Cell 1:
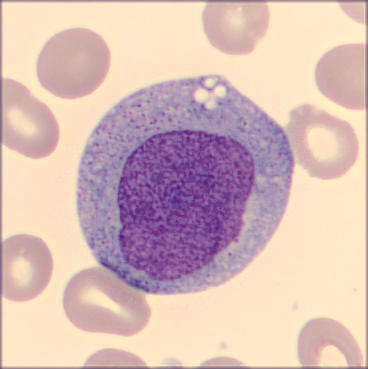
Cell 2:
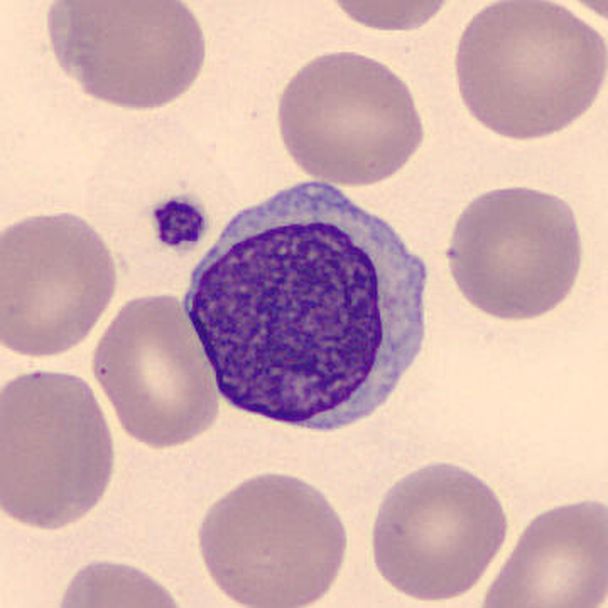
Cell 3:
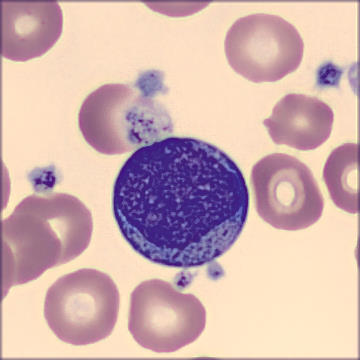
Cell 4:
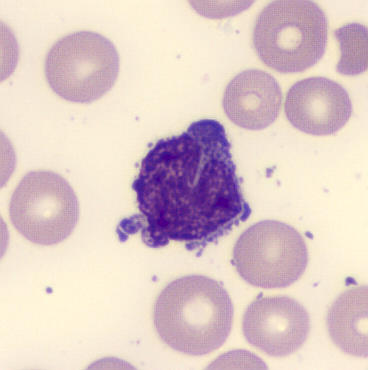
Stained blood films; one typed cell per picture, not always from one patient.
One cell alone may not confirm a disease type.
Cell 1: monoblast
Cell 2: marginal zone lymphoma cell
Cell 3: myeloblast
Cell 4: lymphoblast